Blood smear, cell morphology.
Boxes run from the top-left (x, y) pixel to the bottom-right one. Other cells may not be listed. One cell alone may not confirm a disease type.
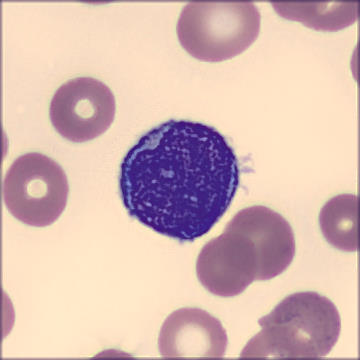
Undifferentiated blast: (116, 116) to (241, 242)